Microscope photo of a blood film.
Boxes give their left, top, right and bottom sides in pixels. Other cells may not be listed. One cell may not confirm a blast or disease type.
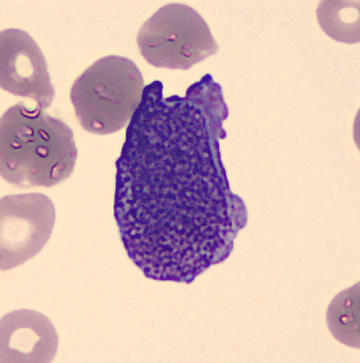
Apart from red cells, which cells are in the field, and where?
Acute promyelocytic leukemia (AML-M3) cell: left=111, top=76, right=244, bottom=286